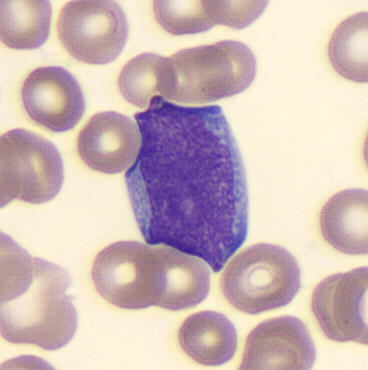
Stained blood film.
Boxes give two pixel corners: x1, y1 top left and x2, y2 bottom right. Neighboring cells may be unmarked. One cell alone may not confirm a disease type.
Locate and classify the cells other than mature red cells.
Myeloblast: x1=121 y1=93 x2=257 y2=275